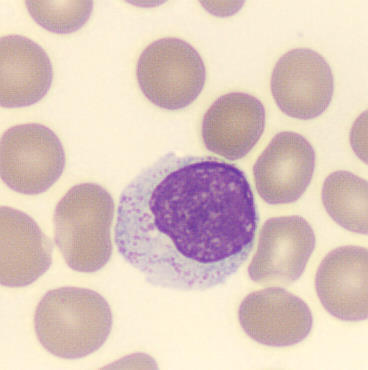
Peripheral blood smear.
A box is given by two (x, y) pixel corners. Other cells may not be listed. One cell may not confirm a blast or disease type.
Large granular lymphocyte: (112, 150)-(260, 294)